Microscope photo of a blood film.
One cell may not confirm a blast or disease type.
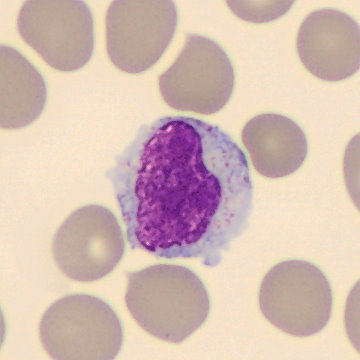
This is a chronic lymphocytic leukemia cell.